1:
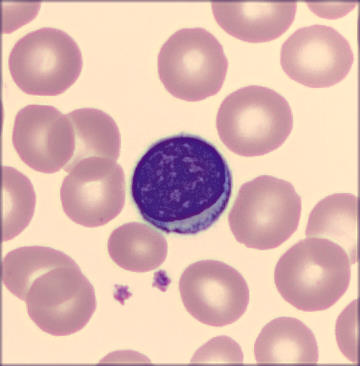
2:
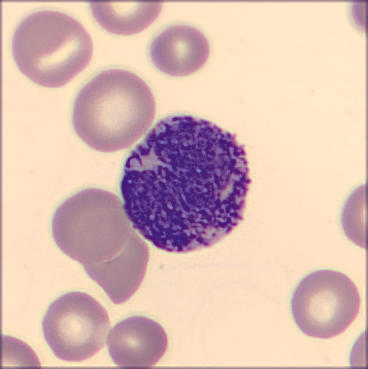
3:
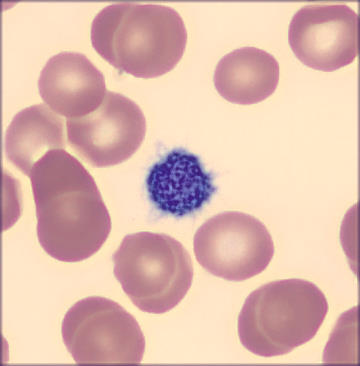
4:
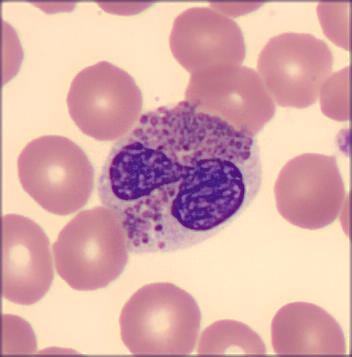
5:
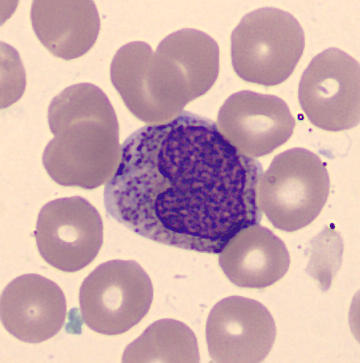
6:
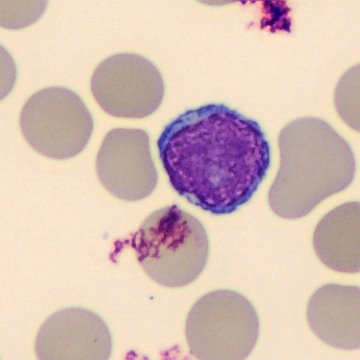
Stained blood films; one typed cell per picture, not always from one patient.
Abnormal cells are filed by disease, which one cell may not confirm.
1: lymphocyte
2: basophil
3: giant platelet
4: eosinophil
5: metamyelocyte
6: lymphocyte